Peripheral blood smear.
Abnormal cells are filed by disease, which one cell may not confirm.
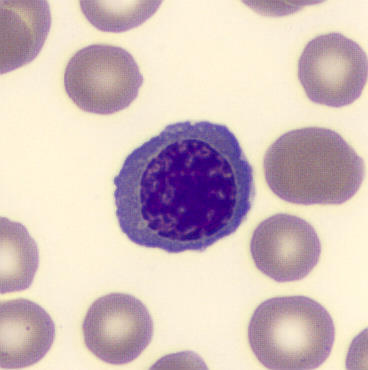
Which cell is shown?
This is an erythroblast.